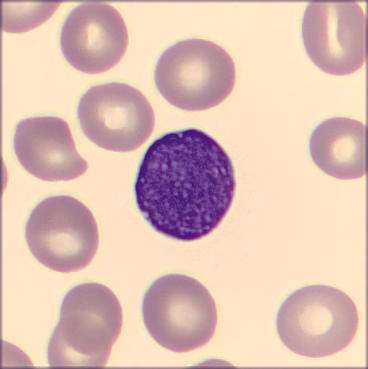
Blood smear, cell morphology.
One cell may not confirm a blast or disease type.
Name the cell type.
Lymphoblast.